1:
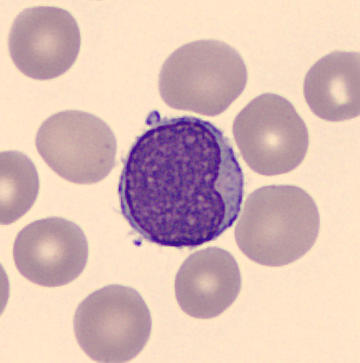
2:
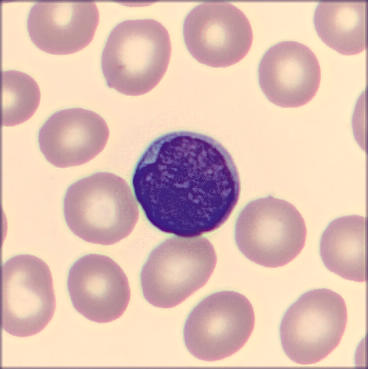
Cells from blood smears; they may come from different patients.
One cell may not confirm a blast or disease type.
1: mantle cell lymphoma cell
2: chronic lymphocytic leukemia cell